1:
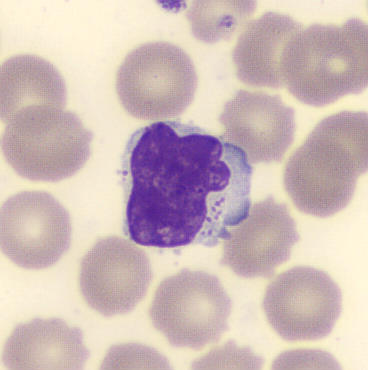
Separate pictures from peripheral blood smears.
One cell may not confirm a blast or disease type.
Large granular lymphocyte.
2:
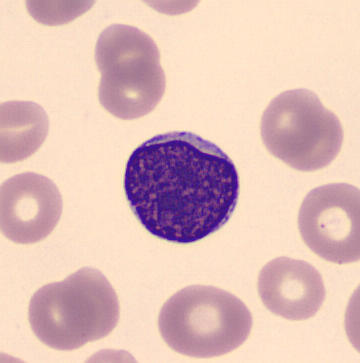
Lymphocyte.
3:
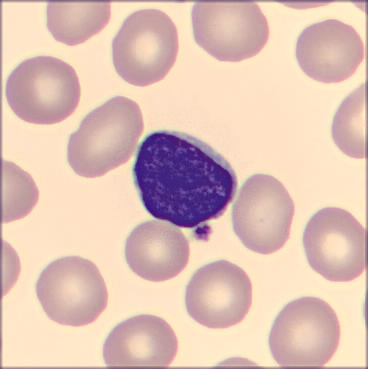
Chronic lymphocytic leukemia cell.
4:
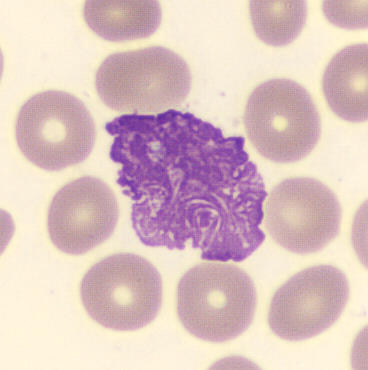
Lysed cell.